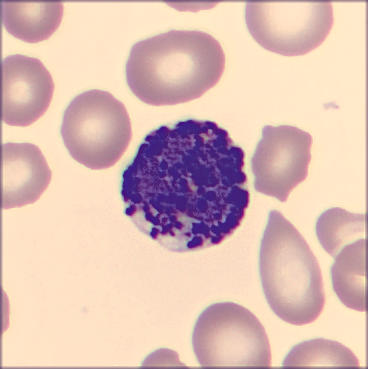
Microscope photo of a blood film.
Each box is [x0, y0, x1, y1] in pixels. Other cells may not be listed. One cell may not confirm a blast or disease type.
Basophil: [117, 117, 252, 254]